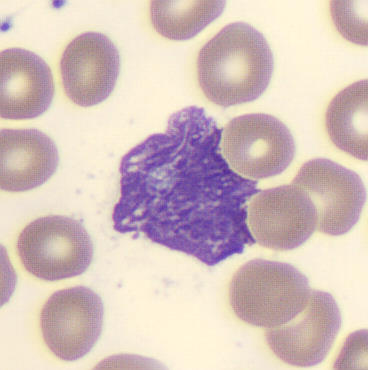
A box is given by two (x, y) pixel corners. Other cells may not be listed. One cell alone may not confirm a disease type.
Microscope photo of a blood film.
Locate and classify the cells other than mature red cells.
Lysed cell: (109, 105)-(259, 268)